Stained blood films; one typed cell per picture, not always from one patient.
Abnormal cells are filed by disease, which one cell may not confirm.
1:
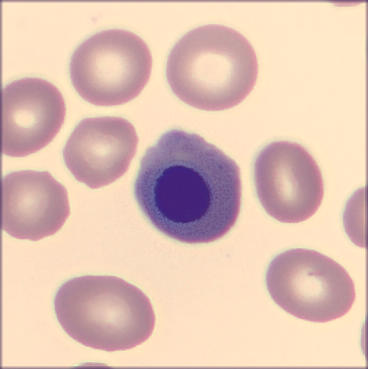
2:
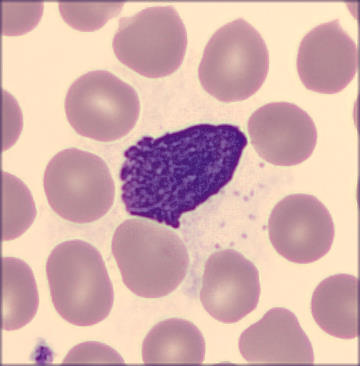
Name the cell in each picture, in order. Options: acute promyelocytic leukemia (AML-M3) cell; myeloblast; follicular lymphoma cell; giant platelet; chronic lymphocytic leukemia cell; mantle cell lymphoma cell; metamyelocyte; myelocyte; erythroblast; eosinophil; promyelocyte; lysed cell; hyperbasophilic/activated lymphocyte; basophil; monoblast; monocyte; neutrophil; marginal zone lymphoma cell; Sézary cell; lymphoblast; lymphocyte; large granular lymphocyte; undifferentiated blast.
1: erythroblast
2: lysed cell